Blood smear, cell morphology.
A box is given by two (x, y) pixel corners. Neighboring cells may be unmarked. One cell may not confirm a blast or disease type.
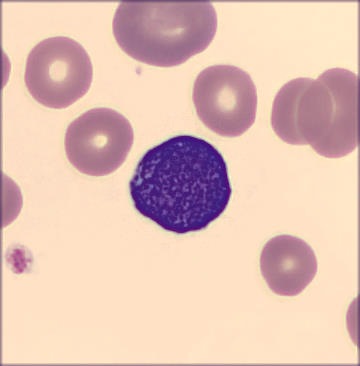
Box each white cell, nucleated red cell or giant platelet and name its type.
Lymphoblast: (127, 133)-(232, 235)